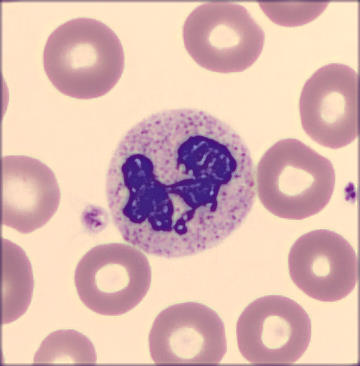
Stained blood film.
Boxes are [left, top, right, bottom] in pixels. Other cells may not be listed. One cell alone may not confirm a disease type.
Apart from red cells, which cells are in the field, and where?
Neutrophil: [104, 105, 255, 257]